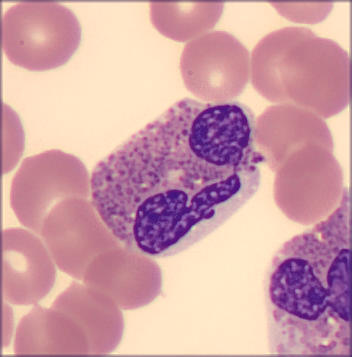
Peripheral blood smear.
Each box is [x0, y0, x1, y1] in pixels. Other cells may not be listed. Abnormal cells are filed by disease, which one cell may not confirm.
Eosinophil: [90, 95, 260, 259]
Eosinophil: [261, 194, 352, 356]